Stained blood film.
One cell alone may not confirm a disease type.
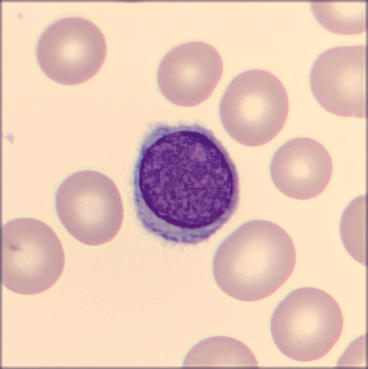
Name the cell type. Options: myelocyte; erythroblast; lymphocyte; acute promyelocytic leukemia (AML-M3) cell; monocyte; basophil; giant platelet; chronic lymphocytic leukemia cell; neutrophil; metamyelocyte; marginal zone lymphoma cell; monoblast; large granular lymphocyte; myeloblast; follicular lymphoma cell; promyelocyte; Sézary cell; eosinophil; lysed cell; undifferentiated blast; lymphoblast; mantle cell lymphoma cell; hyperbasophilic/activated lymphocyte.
Marginal zone lymphoma cell.